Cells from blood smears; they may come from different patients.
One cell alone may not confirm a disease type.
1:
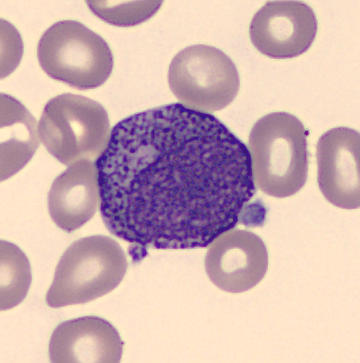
Promyelocyte.
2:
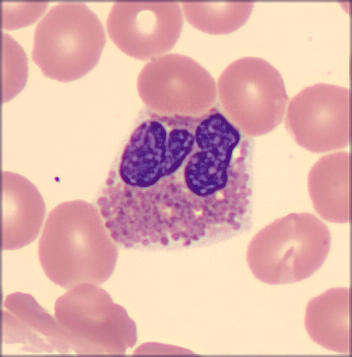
Eosinophil.